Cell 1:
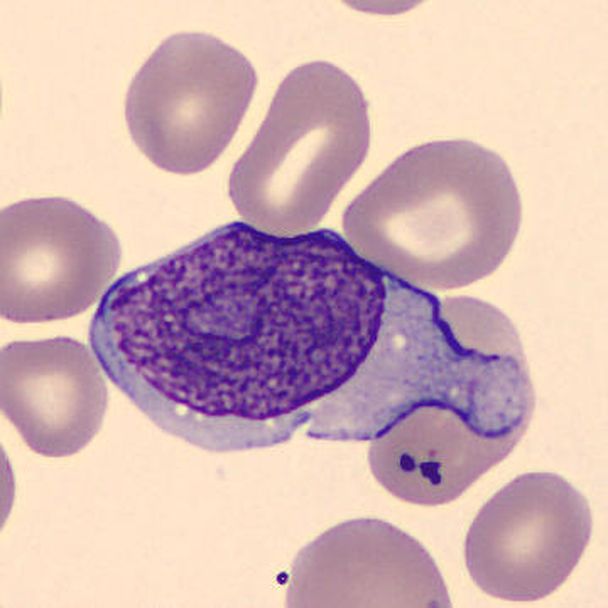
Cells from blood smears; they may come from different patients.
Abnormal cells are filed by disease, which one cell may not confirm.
Myeloblast.
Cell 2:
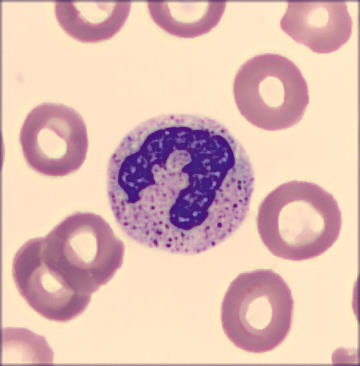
Neutrophil.